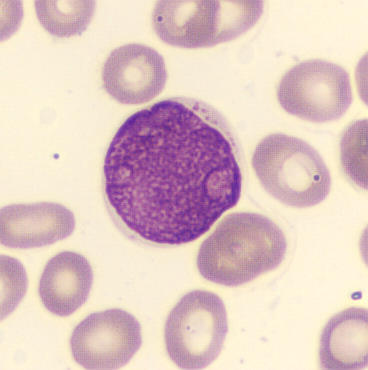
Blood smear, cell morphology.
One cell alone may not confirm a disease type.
Classified as a lymphoblast.